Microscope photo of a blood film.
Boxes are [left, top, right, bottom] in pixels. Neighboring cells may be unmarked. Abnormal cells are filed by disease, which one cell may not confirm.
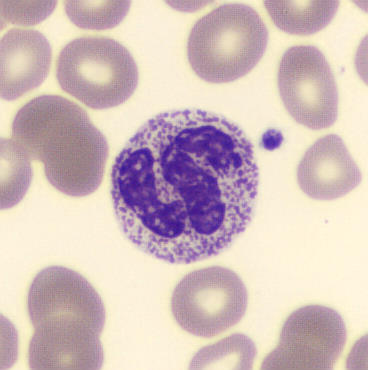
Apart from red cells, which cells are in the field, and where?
Neutrophil: [108, 106, 262, 267]